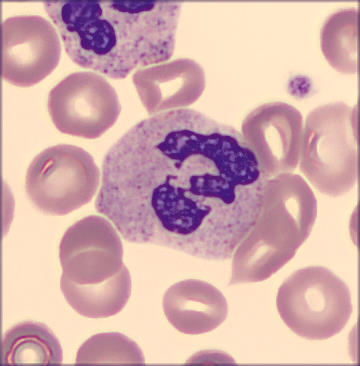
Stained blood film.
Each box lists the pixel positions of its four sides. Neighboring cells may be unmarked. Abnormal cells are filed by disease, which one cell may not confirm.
left=96, top=107, right=261, bottom=260: neutrophil